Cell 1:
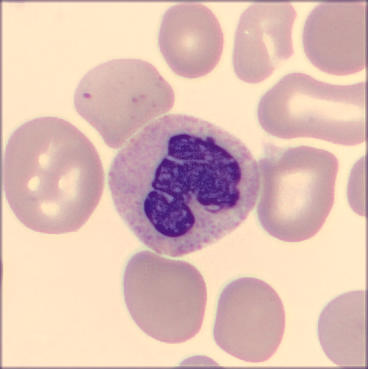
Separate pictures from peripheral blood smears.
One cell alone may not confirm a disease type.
Neutrophil.
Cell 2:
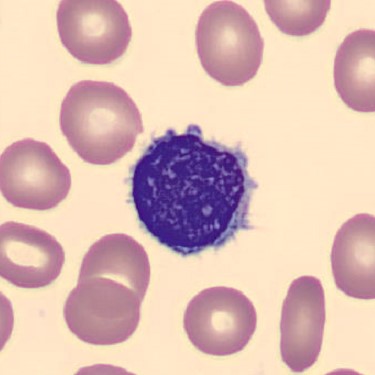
Lymphocyte.